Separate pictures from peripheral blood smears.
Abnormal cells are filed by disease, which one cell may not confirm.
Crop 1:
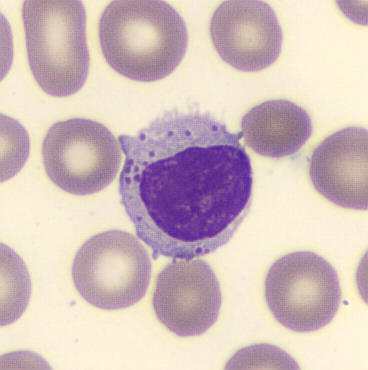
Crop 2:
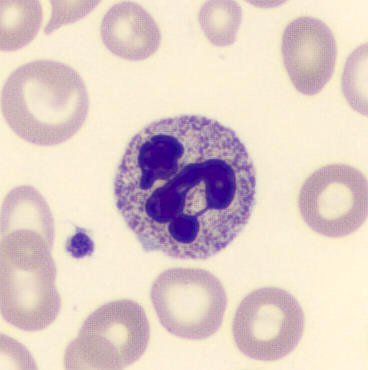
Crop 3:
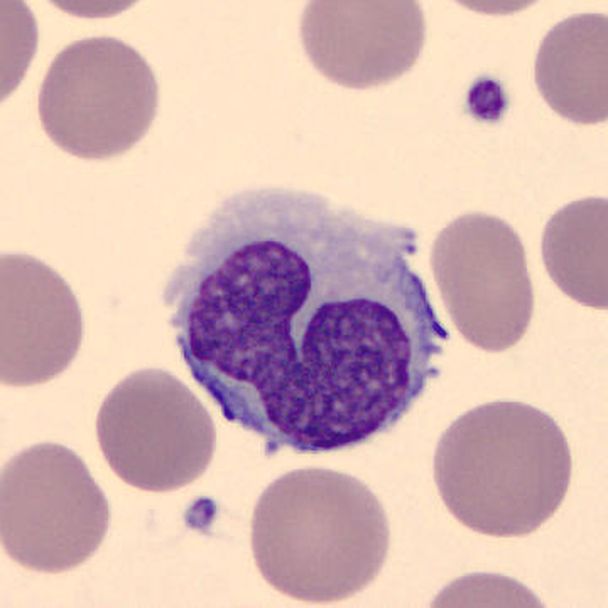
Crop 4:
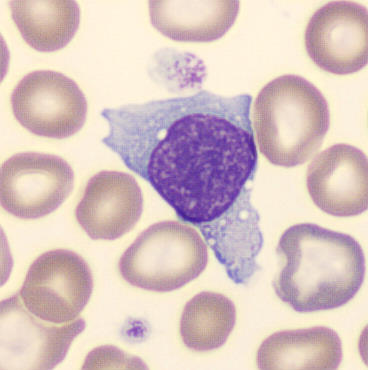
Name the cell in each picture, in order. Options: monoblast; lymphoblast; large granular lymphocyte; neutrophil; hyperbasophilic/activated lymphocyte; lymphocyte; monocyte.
Crop 1: large granular lymphocyte
Crop 2: neutrophil
Crop 3: monocyte
Crop 4: hyperbasophilic/activated lymphocyte